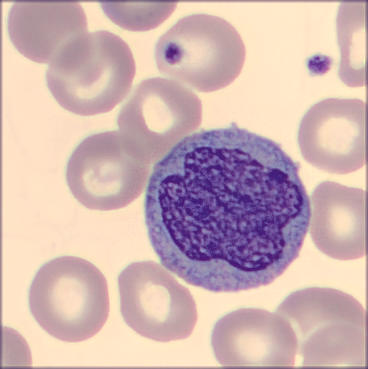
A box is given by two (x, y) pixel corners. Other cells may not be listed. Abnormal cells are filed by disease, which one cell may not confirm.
Stained blood film.
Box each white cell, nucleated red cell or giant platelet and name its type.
Monocyte: (142, 124)-(310, 295)